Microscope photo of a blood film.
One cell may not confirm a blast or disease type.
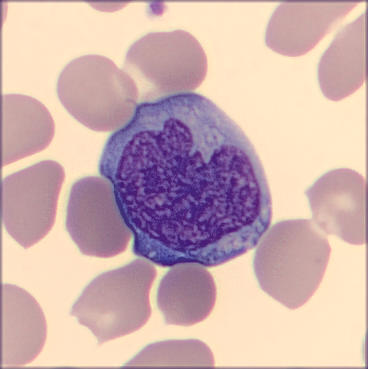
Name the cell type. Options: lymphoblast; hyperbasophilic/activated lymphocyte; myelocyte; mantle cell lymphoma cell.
Hyperbasophilic/activated lymphocyte.